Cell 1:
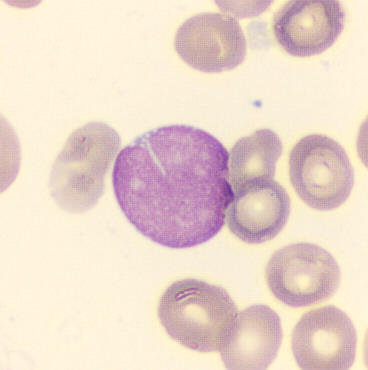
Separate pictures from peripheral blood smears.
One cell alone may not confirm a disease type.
Lymphoblast.
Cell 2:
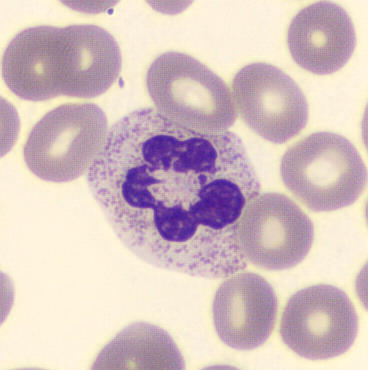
Neutrophil.
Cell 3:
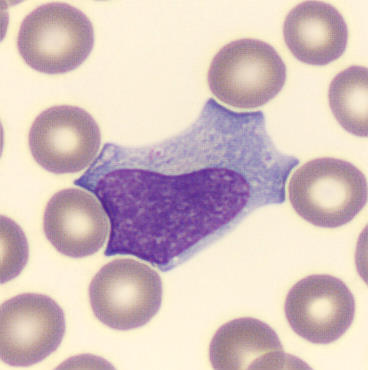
Hyperbasophilic/activated lymphocyte.
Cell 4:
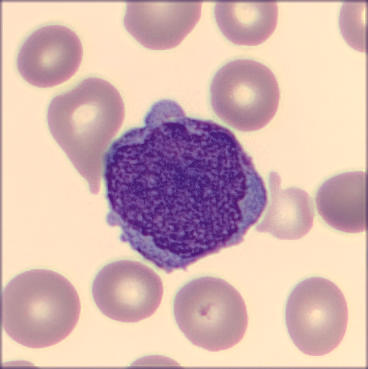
Acute promyelocytic leukemia (AML-M3) cell.